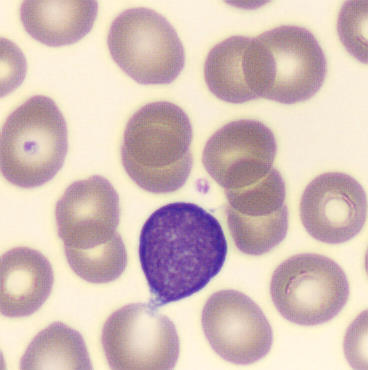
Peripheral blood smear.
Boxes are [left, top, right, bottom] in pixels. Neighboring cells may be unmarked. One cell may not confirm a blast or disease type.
[134, 197, 228, 305]: lymphoblast